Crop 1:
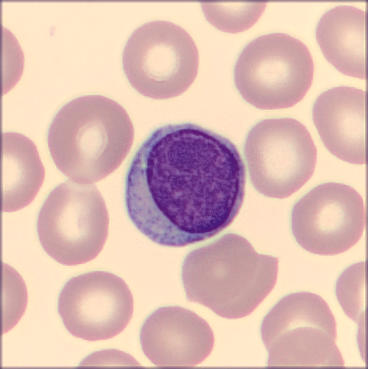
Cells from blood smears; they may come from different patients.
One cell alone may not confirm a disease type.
Lymphocyte.
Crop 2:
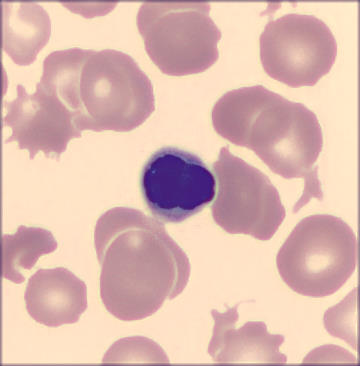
Erythroblast.
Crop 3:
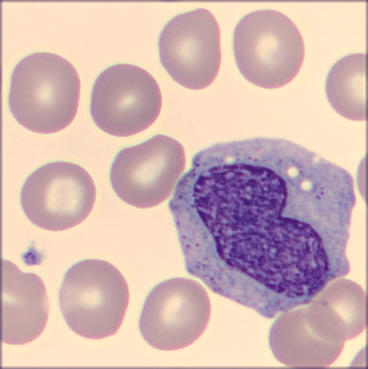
Monocyte.
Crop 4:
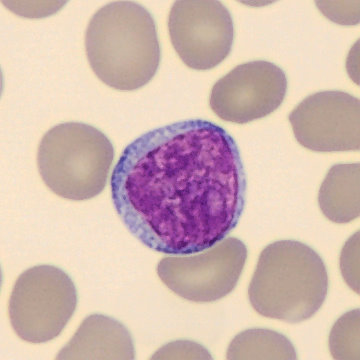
Chronic lymphocytic leukemia cell.